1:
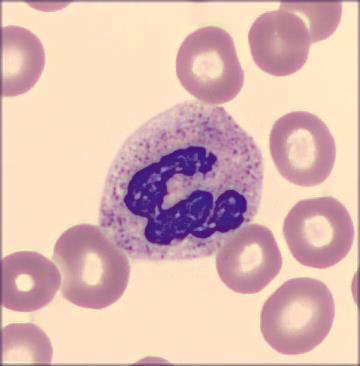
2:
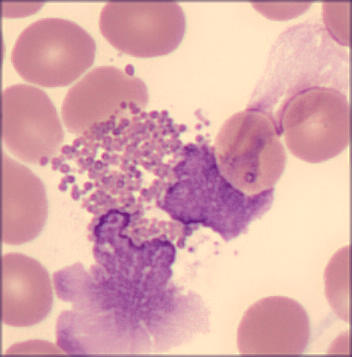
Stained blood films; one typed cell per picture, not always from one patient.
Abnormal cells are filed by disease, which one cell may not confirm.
1: neutrophil
2: eosinophil